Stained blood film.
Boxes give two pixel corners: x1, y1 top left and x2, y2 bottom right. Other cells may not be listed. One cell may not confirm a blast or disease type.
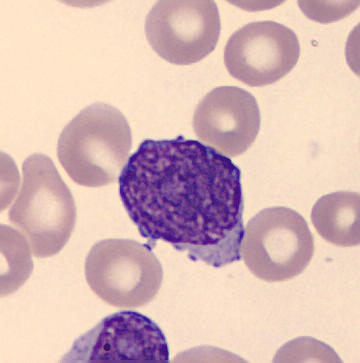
Lymphoblast: x1=118 y1=132 x2=246 y2=269